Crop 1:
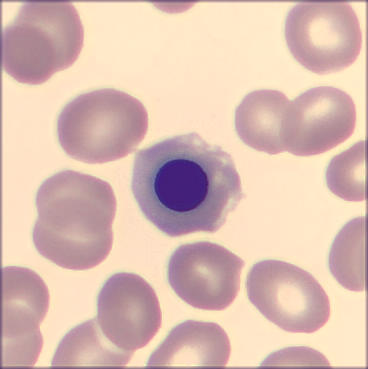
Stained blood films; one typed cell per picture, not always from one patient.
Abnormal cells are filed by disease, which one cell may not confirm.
Erythroblast.
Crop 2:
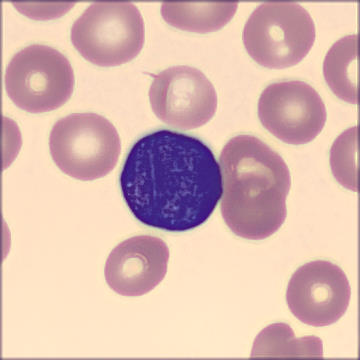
Undifferentiated blast.